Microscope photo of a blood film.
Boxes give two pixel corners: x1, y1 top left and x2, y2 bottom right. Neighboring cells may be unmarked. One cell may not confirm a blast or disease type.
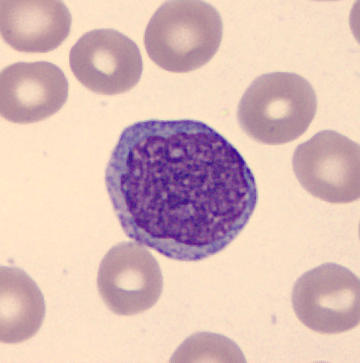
x1=101 y1=115 x2=257 y2=263: lymphoblast